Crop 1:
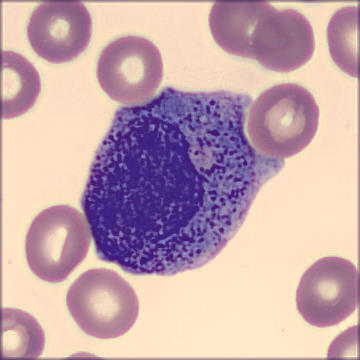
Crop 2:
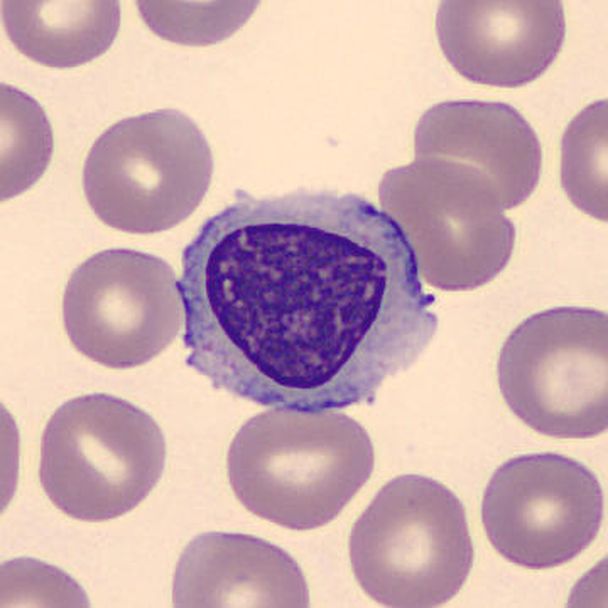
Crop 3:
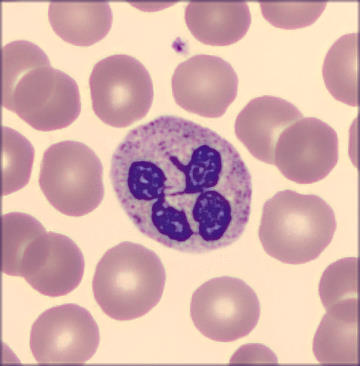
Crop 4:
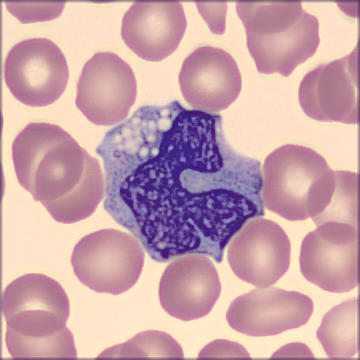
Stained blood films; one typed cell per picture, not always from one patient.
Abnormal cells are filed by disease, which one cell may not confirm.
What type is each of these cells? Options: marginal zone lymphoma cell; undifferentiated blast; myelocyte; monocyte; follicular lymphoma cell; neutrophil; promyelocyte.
Crop 1: promyelocyte
Crop 2: marginal zone lymphoma cell
Crop 3: neutrophil
Crop 4: monocyte